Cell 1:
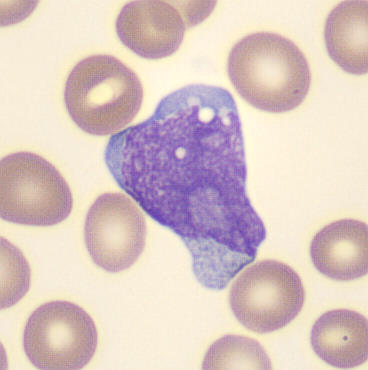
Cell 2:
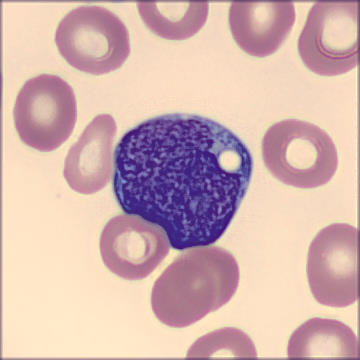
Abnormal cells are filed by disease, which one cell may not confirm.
Stained blood films; one typed cell per picture, not always from one patient.
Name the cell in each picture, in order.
Cell 1: myeloblast
Cell 2: undifferentiated blast